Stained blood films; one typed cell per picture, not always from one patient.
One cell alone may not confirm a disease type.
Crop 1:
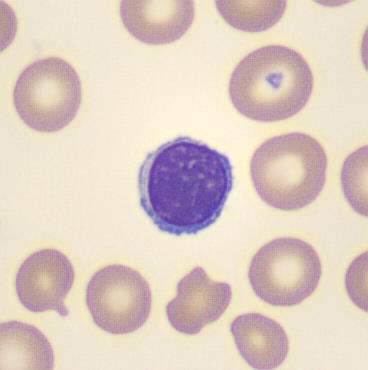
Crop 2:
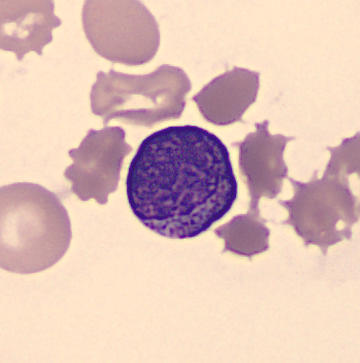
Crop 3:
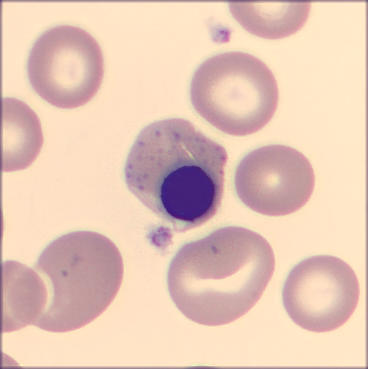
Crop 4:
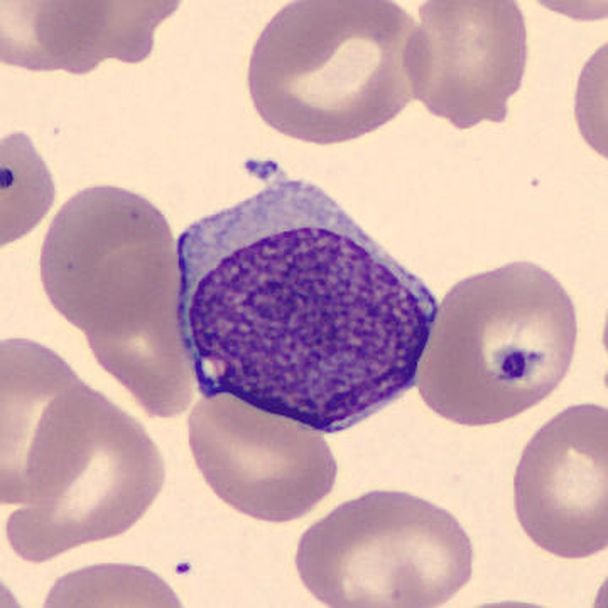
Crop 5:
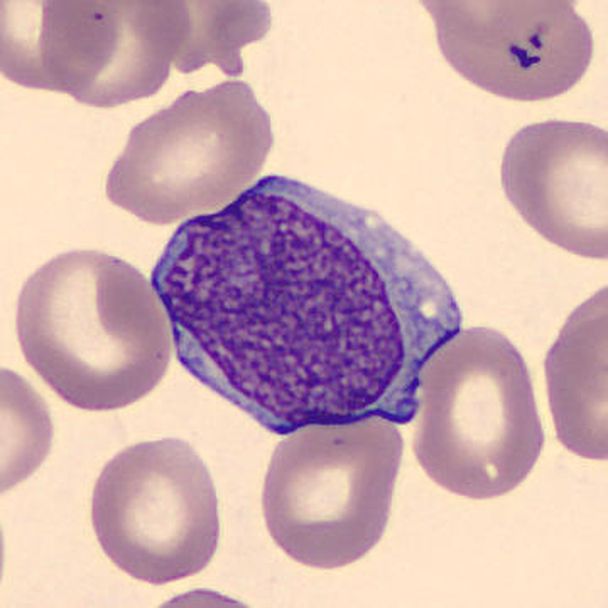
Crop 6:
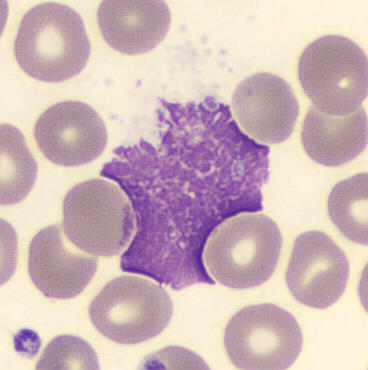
Crop 1: lymphocyte
Crop 2: myelocyte
Crop 3: erythroblast
Crop 4: myeloblast
Crop 5: myeloblast
Crop 6: lysed cell